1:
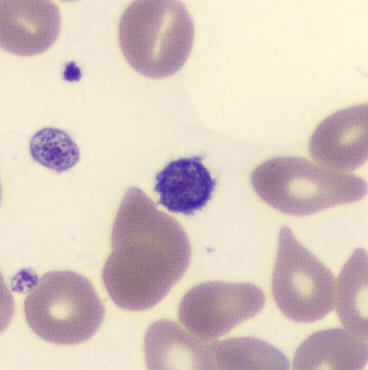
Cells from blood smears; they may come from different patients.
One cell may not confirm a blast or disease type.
Giant platelet.
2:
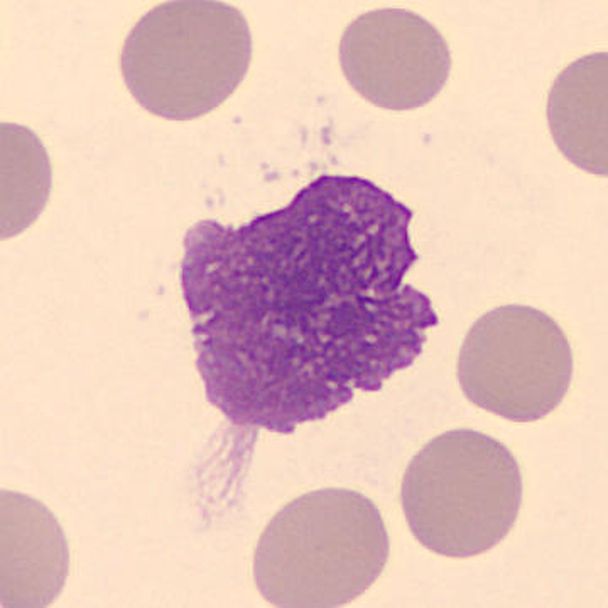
Lysed cell.